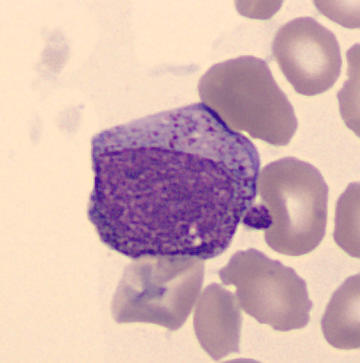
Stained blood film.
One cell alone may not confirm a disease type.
Cell type: promyelocyte.